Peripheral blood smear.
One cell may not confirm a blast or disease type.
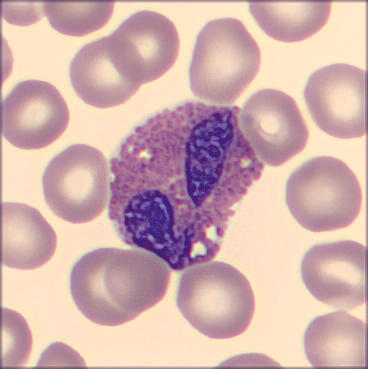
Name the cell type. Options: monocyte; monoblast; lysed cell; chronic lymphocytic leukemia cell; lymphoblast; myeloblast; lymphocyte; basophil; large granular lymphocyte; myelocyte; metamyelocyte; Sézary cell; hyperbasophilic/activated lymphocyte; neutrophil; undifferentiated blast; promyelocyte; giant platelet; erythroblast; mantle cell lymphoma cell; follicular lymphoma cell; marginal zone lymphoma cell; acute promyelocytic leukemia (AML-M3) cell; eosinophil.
The cell is an eosinophil.